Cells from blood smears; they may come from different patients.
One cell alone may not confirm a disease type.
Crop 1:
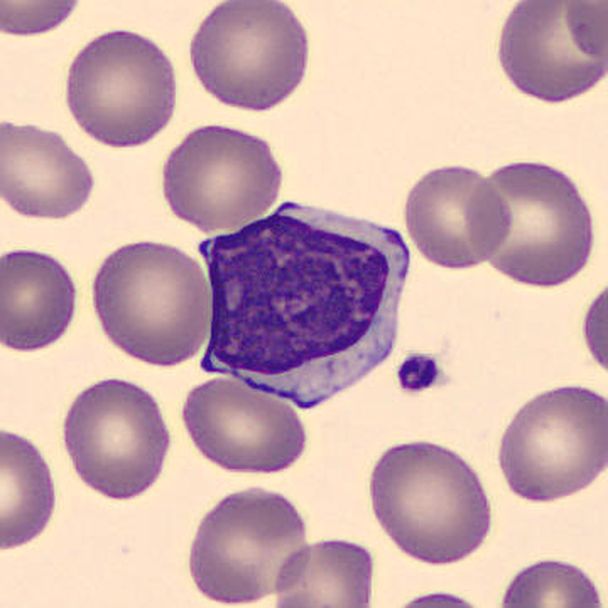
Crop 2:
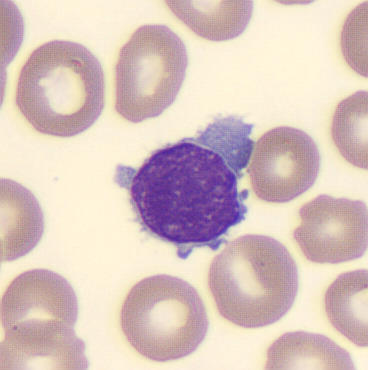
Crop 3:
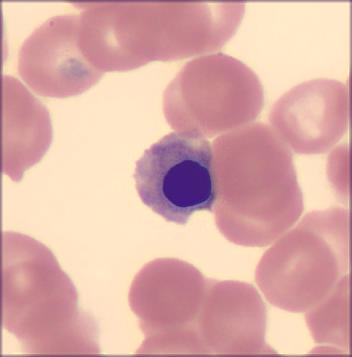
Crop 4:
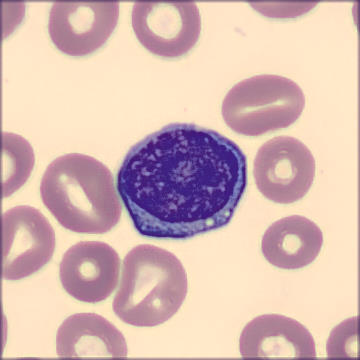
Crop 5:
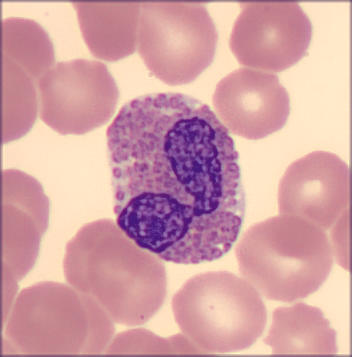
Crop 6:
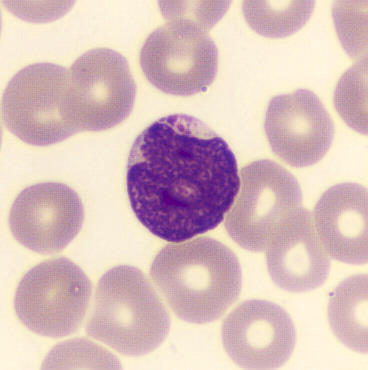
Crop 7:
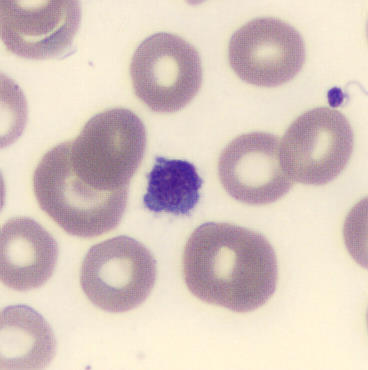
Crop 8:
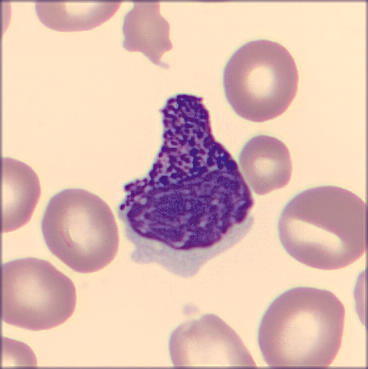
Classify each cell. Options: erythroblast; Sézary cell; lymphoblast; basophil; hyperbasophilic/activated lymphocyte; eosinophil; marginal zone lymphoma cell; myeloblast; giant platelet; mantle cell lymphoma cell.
Crop 1: marginal zone lymphoma cell
Crop 2: marginal zone lymphoma cell
Crop 3: erythroblast
Crop 4: mantle cell lymphoma cell
Crop 5: eosinophil
Crop 6: myeloblast
Crop 7: giant platelet
Crop 8: basophil